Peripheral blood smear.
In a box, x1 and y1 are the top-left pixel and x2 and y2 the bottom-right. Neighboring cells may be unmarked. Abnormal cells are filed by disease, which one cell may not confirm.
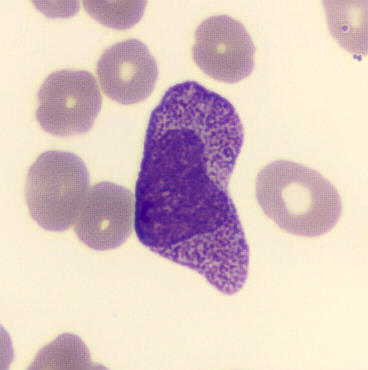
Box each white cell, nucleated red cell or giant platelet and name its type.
Acute promyelocytic leukemia (AML-M3) cell: x1=131 y1=72 x2=252 y2=296